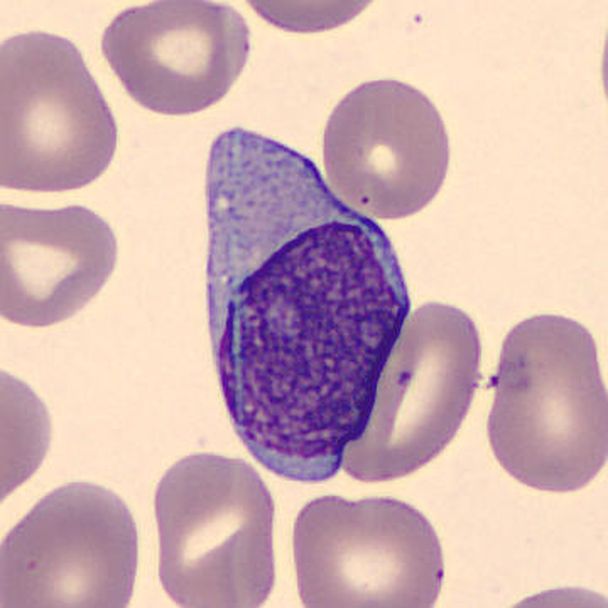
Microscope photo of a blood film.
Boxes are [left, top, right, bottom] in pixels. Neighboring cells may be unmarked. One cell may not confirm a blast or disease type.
[206, 124, 415, 484]: myeloblast